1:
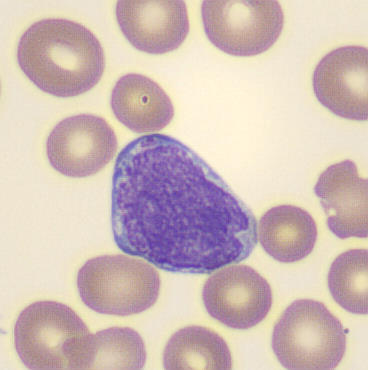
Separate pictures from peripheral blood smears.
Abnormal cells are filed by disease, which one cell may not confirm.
Undifferentiated blast.
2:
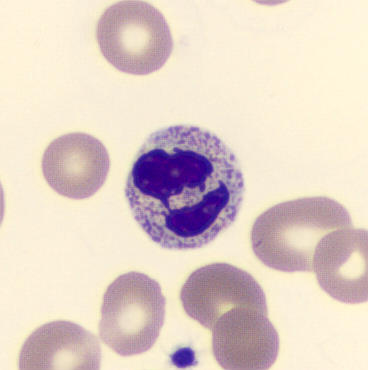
Neutrophil.
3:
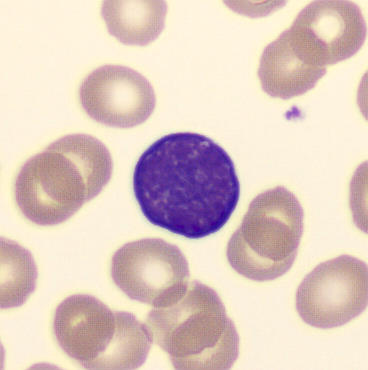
Mantle cell lymphoma cell.
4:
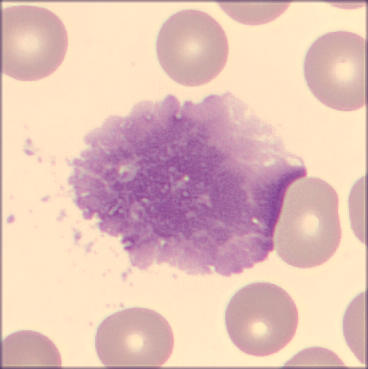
Lysed cell.
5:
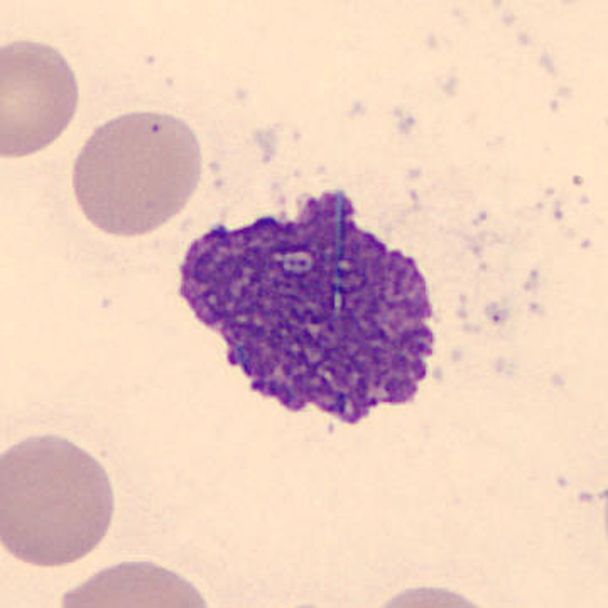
Lysed cell.
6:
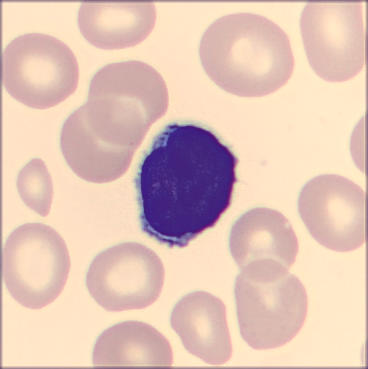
Sézary cell.